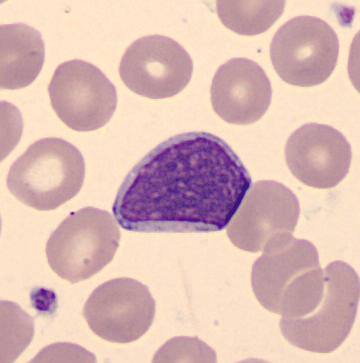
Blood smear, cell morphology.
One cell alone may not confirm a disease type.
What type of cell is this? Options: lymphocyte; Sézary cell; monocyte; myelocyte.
The cell is a lymphocyte.